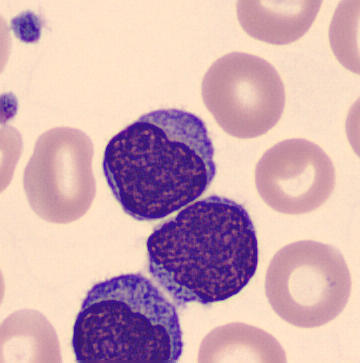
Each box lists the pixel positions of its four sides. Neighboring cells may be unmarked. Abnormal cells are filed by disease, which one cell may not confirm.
Stained blood film.
Marginal zone lymphoma cell: left=71, top=270, right=184, bottom=363
Marginal zone lymphoma cell: left=101, top=104, right=216, bottom=222
Marginal zone lymphoma cell: left=146, top=196, right=258, bottom=305
3 cells are marked: marginal zone lymphoma cell (3).